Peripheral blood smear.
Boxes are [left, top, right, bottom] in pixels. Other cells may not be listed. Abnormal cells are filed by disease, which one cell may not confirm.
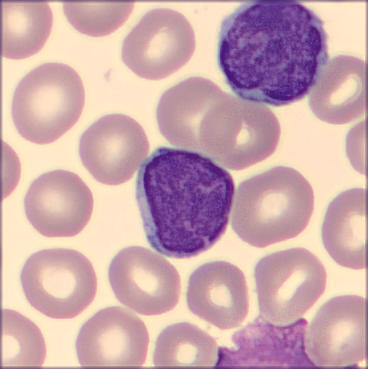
3 cells are marked: chronic lymphocytic leukemia cell (2) and lysed cell (1).
Chronic lymphocytic leukemia cell: [135, 144, 234, 257]
Chronic lymphocytic leukemia cell: [204, 0, 323, 94]
Lysed cell: [209, 304, 308, 364]